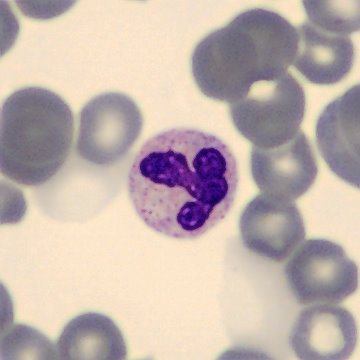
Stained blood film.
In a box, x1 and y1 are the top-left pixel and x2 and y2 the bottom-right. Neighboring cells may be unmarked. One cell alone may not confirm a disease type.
x1=126 y1=125 x2=239 y2=241: neutrophil